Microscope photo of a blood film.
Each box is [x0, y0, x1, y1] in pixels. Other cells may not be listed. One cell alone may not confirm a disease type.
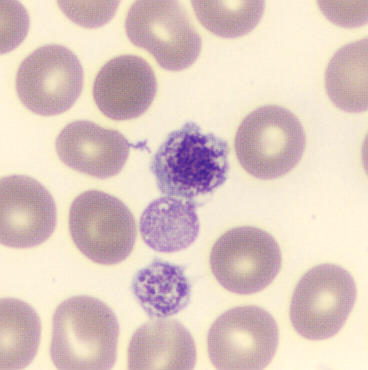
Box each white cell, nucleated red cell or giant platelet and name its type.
Giant platelet: [130, 256, 191, 317]
Giant platelet: [138, 194, 201, 253]
Giant platelet: [149, 119, 232, 207]
3 cells are marked: giant platelet (3).